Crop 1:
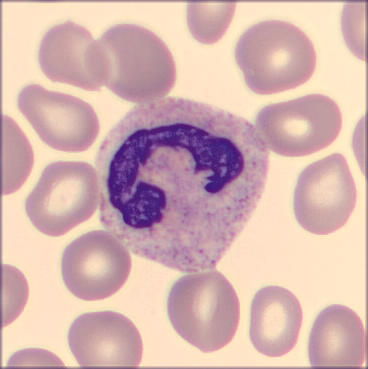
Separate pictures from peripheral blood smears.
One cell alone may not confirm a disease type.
Neutrophil.
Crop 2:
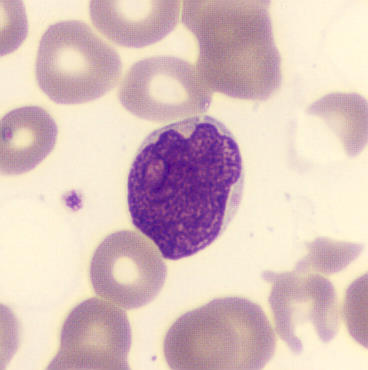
Myeloblast.
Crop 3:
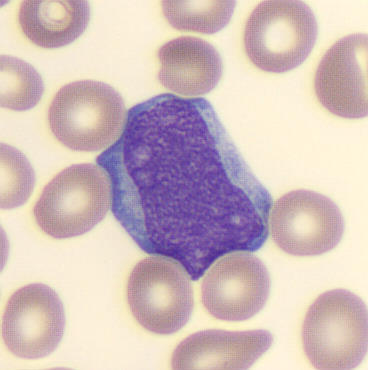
Undifferentiated blast.
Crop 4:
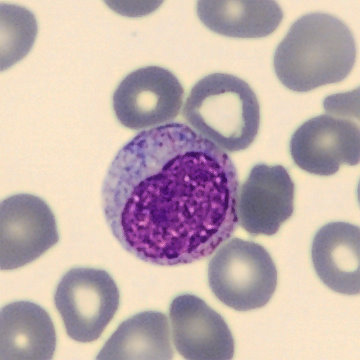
Myelocyte.
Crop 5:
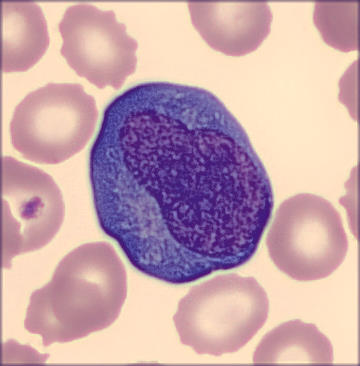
Hyperbasophilic/activated lymphocyte.
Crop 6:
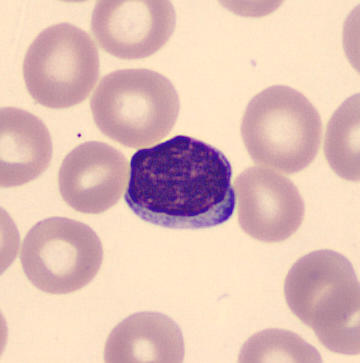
Chronic lymphocytic leukemia cell.